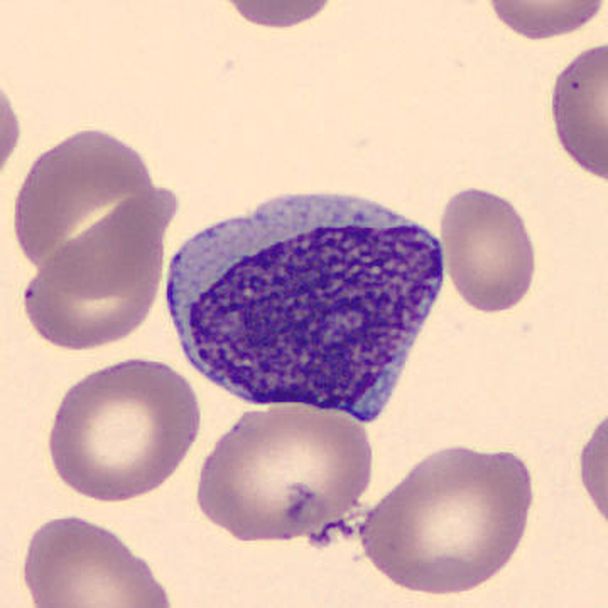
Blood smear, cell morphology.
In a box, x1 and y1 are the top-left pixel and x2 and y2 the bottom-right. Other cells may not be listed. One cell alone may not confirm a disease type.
Myeloblast: x1=165 y1=189 x2=447 y2=428